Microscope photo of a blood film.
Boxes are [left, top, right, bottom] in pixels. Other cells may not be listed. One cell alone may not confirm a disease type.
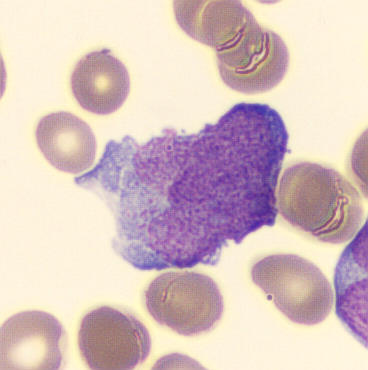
Acute promyelocytic leukemia (AML-M3) cell: [74, 108, 293, 275]